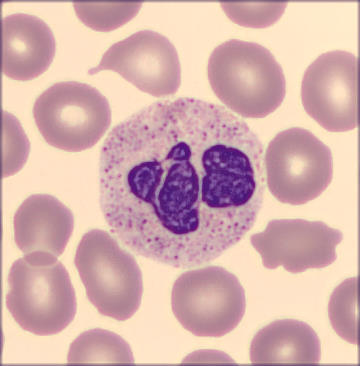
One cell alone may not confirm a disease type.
Peripheral blood smear.
Neutrophil.